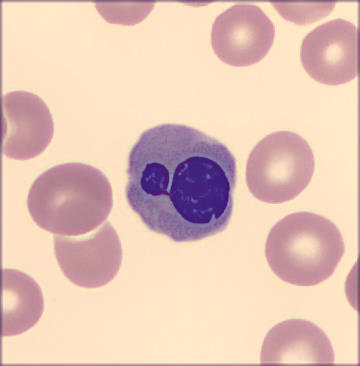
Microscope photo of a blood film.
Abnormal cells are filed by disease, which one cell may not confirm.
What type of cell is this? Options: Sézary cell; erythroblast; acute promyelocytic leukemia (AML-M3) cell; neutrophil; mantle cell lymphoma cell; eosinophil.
This is an erythroblast.